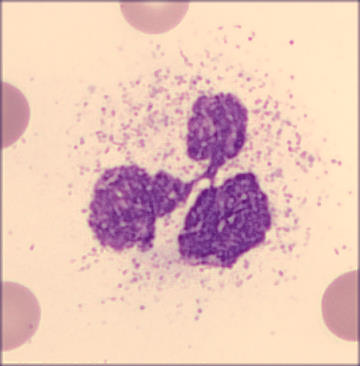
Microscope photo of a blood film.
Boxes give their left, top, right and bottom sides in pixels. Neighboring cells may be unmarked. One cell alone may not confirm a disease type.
Lysed cell: left=85, top=57, right=310, bottom=296